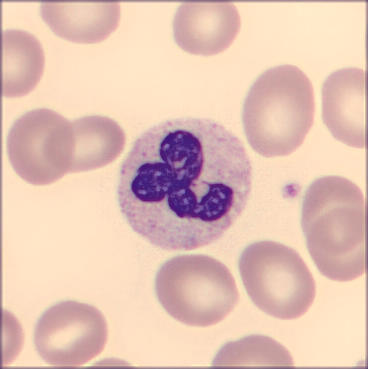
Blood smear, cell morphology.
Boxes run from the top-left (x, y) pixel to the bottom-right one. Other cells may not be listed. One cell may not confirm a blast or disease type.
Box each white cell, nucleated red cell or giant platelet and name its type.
Neutrophil: (117, 114) to (251, 254)